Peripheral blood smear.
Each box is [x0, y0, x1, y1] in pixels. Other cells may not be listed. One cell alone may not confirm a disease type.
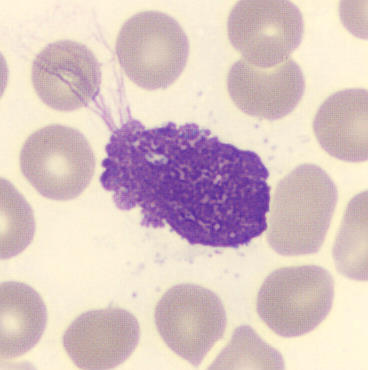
Lysed cell: [97, 118, 274, 254]